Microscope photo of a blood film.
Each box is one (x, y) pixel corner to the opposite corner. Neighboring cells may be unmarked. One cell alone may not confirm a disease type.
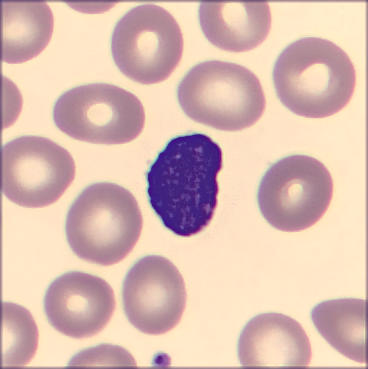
(144, 129) to (222, 237): lymphoblast